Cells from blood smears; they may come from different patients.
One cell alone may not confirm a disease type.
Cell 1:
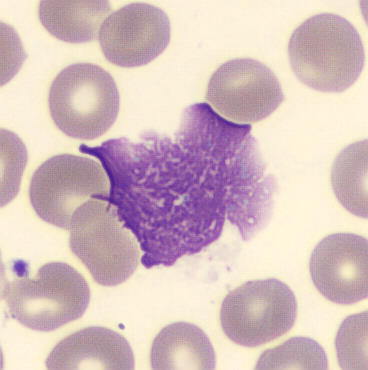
Lysed cell.
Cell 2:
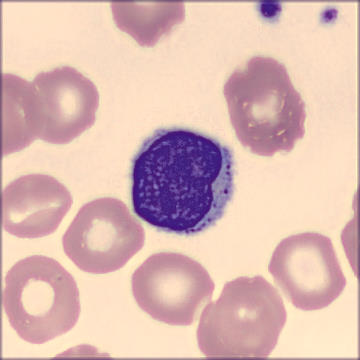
Large granular lymphocyte.
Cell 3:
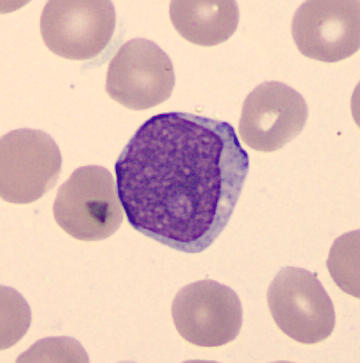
Mantle cell lymphoma cell.
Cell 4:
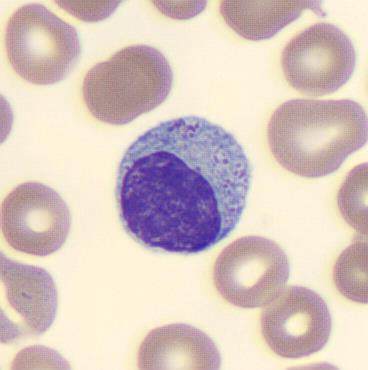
Large granular lymphocyte.